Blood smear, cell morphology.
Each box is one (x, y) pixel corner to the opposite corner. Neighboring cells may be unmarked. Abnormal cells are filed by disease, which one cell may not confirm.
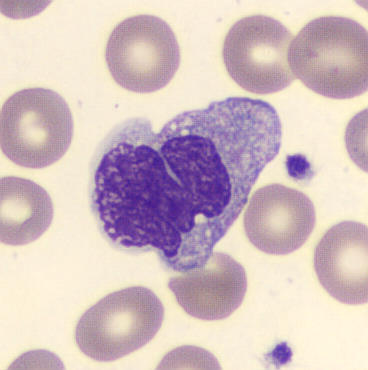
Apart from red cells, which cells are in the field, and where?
Monocyte: (84, 98) to (286, 275)